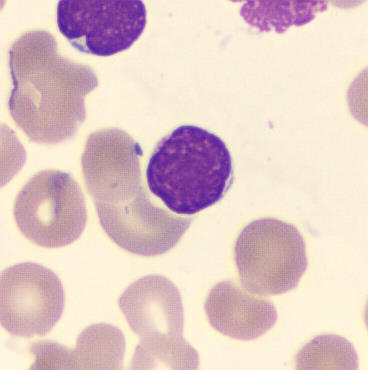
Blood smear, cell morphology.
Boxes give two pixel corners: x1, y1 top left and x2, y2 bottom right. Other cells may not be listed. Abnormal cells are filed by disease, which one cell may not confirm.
x1=69 y1=0 x2=166 y2=72: follicular lymphoma cell
x1=146 y1=120 x2=236 y2=216: follicular lymphoma cell